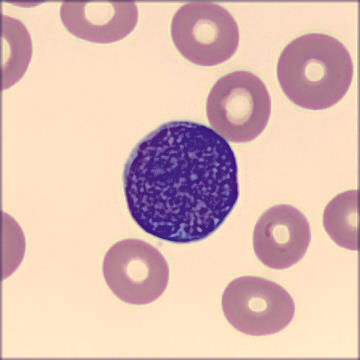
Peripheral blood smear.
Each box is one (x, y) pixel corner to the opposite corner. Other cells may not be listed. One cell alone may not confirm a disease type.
(121, 118) to (242, 244): lymphoblast